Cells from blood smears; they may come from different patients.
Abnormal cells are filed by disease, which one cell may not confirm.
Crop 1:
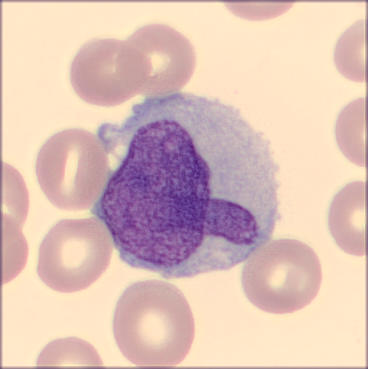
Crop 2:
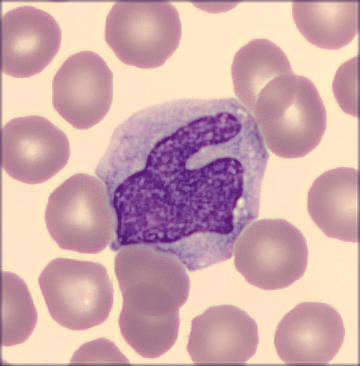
Crop 1: monoblast
Crop 2: monocyte